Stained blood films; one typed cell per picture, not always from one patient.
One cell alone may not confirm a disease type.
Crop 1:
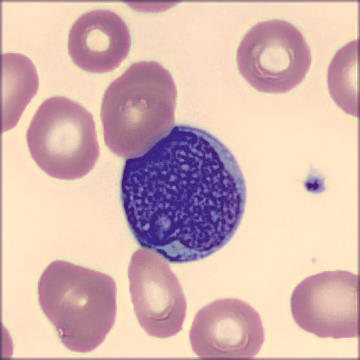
Undifferentiated blast.
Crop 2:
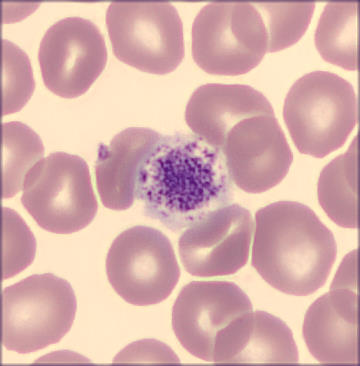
Giant platelet.
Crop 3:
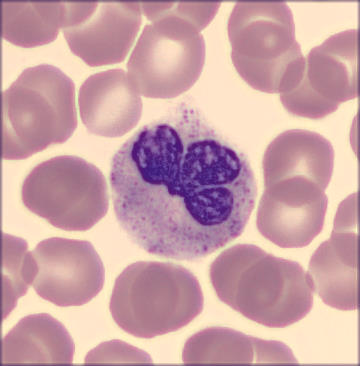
Neutrophil.
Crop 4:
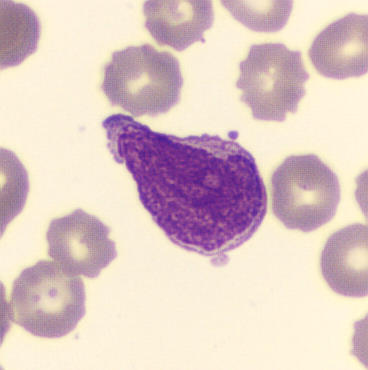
Acute promyelocytic leukemia (AML-M3) cell.